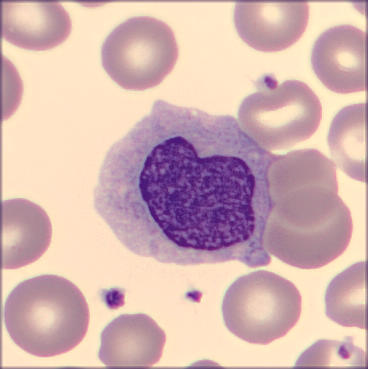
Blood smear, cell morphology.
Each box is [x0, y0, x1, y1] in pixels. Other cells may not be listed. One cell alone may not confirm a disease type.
Monocyte: [93, 101, 272, 269]